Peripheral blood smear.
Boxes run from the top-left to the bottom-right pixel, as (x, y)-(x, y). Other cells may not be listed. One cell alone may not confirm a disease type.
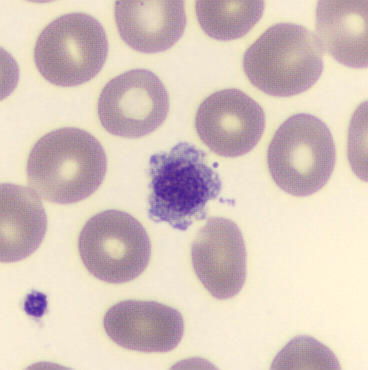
(142, 140)-(223, 230): giant platelet